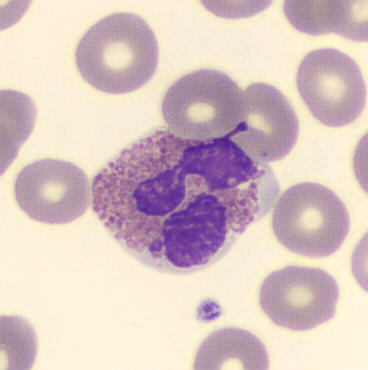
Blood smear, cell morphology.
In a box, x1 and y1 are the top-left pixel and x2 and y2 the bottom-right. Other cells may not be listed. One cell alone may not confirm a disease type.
Eosinophil: x1=89 y1=122 x2=274 y2=277